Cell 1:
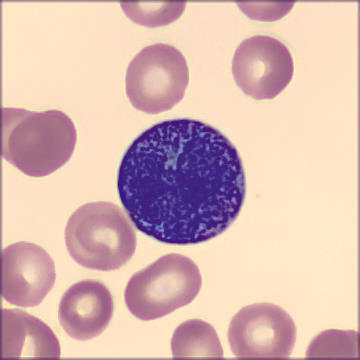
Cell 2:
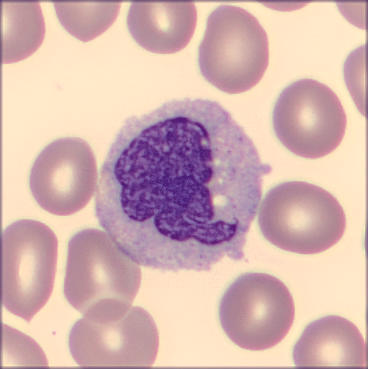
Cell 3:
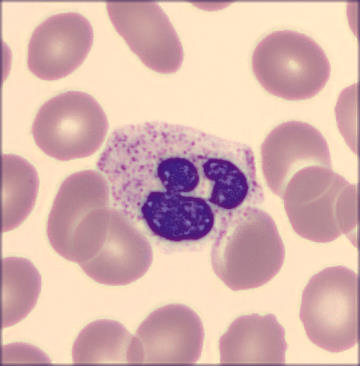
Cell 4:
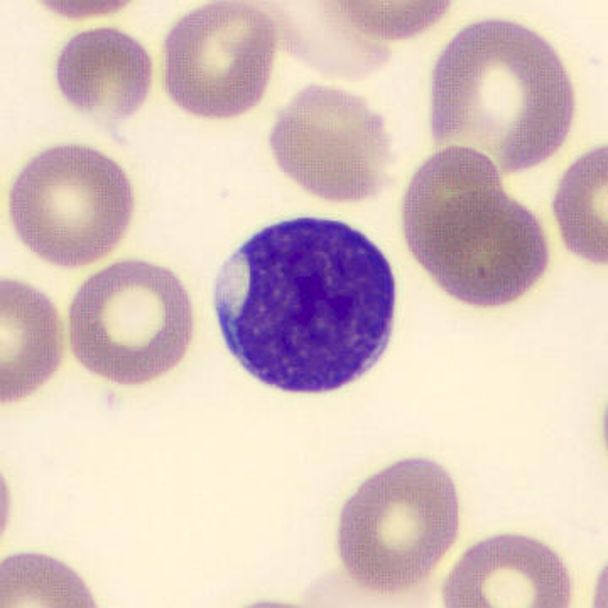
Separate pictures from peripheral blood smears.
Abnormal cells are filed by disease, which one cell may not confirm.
Cell 1: acute promyelocytic leukemia (AML-M3) cell
Cell 2: monocyte
Cell 3: neutrophil
Cell 4: undifferentiated blast